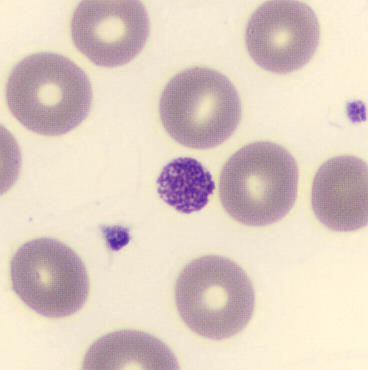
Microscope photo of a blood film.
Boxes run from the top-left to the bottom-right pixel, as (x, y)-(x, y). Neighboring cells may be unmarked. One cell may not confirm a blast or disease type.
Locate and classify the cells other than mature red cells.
Giant platelet: (150, 157)-(225, 210)